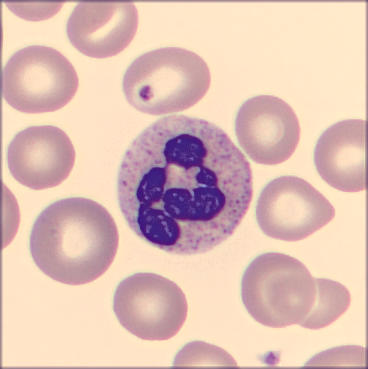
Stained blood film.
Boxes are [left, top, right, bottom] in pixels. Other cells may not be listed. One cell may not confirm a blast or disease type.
[114, 114, 254, 258]: neutrophil